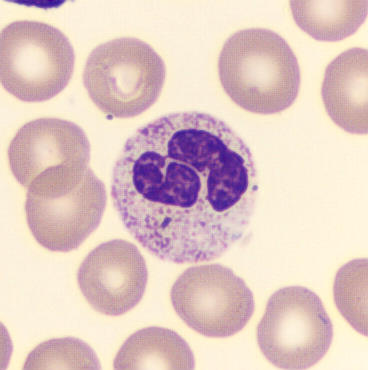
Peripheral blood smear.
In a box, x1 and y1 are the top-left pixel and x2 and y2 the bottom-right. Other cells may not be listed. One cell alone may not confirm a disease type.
x1=110 y1=108 x2=261 y2=266: neutrophil